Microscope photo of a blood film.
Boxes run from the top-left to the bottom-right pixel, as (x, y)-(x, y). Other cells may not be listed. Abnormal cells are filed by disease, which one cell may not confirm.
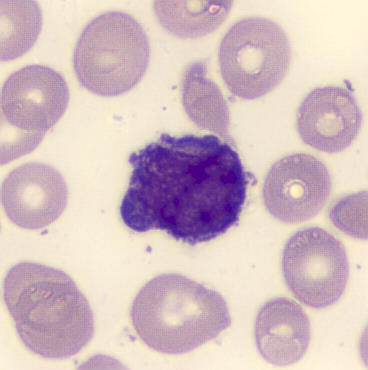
(117, 131)-(253, 246): lymphoblast